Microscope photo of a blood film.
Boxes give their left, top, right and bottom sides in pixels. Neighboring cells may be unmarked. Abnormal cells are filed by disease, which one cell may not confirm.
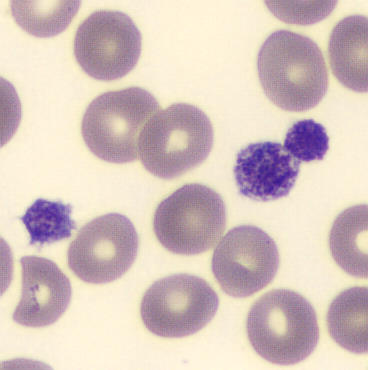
left=232, top=138, right=301, bottom=202: giant platelet